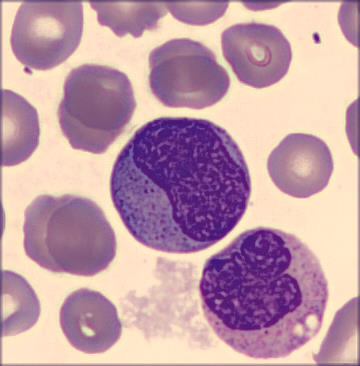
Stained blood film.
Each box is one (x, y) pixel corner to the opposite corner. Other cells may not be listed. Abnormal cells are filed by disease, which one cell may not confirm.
Myelocyte: (107, 115) to (253, 257)
Neutrophil: (186, 221) to (333, 356)